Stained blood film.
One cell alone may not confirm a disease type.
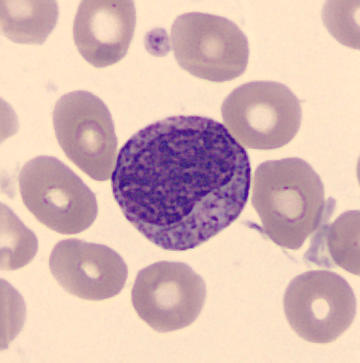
Cell type: myelocyte.